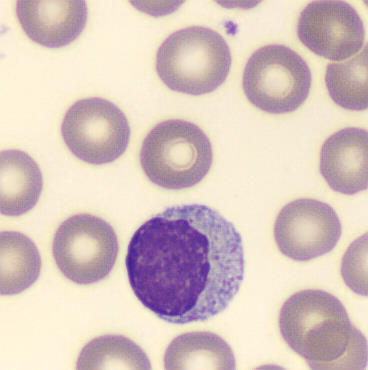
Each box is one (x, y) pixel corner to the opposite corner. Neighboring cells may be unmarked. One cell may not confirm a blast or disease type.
Peripheral blood smear.
(124, 199) to (248, 327): large granular lymphocyte